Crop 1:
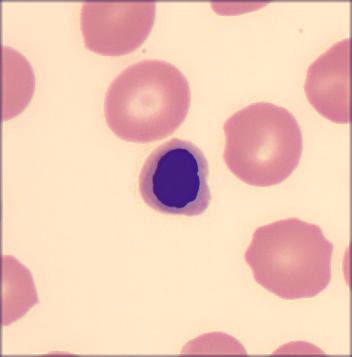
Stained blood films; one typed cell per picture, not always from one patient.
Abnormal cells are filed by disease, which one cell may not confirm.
Erythroblast.
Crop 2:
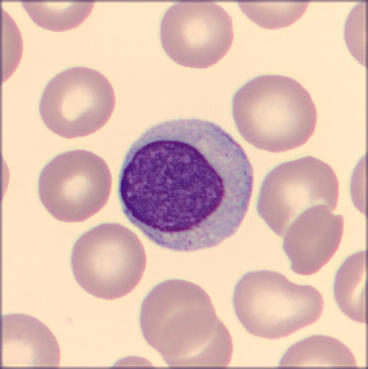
Lymphocyte.